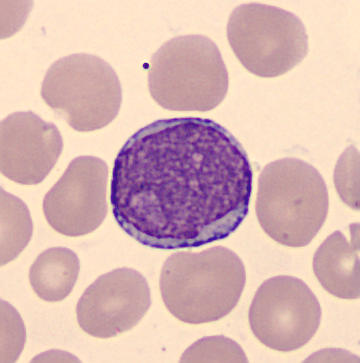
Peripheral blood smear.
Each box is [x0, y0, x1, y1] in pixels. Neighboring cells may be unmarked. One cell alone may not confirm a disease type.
Mantle cell lymphoma cell: [108, 115, 254, 253]